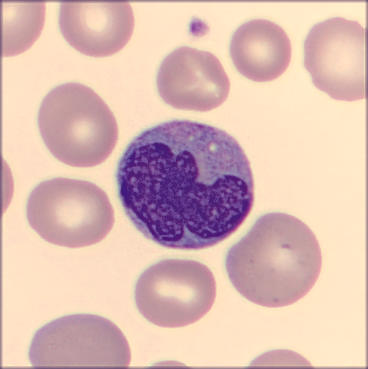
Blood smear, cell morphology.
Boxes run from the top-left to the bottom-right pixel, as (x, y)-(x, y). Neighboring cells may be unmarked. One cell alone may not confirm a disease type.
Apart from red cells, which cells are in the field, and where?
Monocyte: (114, 117)-(256, 252)